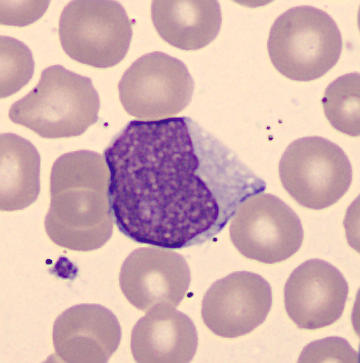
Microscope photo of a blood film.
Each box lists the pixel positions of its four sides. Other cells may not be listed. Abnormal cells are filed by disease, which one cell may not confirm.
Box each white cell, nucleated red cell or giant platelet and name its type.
Mantle cell lymphoma cell: left=100, top=114, right=262, bottom=251